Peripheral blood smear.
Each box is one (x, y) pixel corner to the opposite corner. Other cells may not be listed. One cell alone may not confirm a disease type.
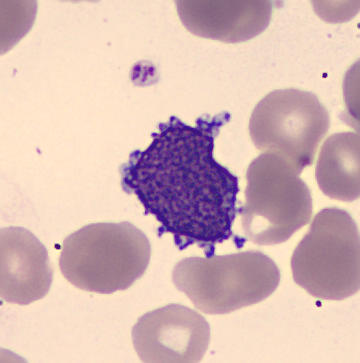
(120, 114) to (239, 254): acute promyelocytic leukemia (AML-M3) cell